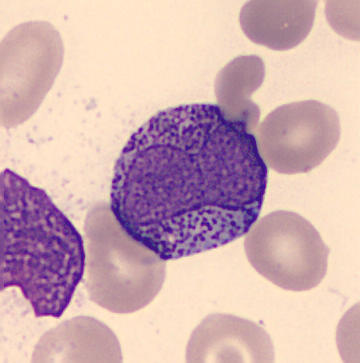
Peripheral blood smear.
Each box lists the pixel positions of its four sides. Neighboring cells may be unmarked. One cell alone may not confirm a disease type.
left=108, top=100, right=269, bottom=261: promyelocyte